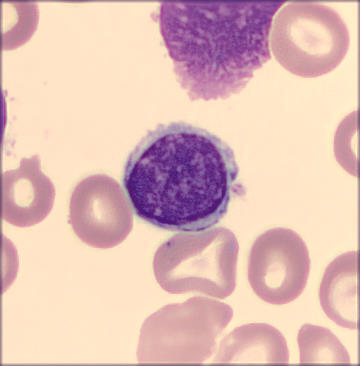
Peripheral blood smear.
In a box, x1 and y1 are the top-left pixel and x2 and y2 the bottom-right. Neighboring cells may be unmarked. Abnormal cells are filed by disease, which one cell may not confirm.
Chronic lymphocytic leukemia cell: x1=121 y1=119 x2=238 y2=231
Chronic lymphocytic leukemia cell: x1=163 y1=0 x2=267 y2=92